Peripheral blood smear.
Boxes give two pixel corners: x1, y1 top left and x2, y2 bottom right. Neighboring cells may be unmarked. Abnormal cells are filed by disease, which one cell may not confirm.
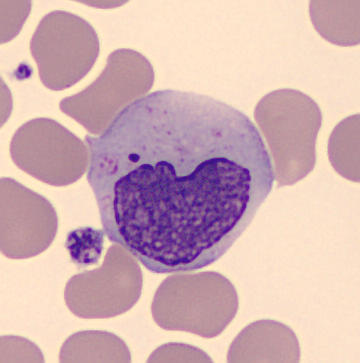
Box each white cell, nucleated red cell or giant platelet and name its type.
Large granular lymphocyte: x1=86 y1=89 x2=268 y2=278